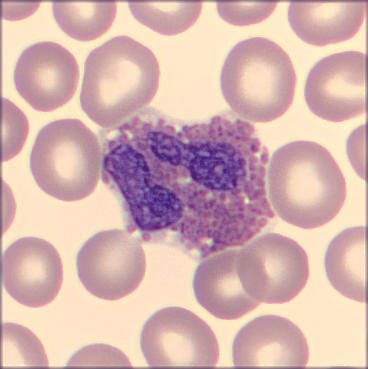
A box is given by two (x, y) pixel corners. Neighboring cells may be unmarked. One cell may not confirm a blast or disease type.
Stained blood film.
Eosinophil: (98, 103)-(276, 262)